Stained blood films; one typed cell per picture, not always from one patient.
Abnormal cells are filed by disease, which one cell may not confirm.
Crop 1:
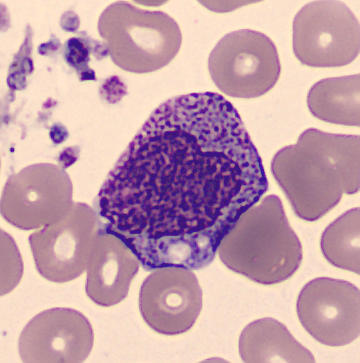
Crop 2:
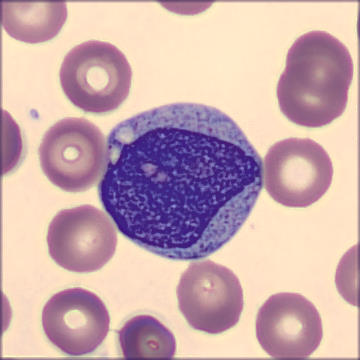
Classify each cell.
Crop 1: myelocyte
Crop 2: acute promyelocytic leukemia (AML-M3) cell